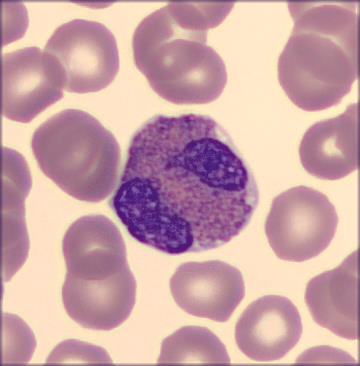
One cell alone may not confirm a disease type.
Blood smear, cell morphology.
Cell type: eosinophil.